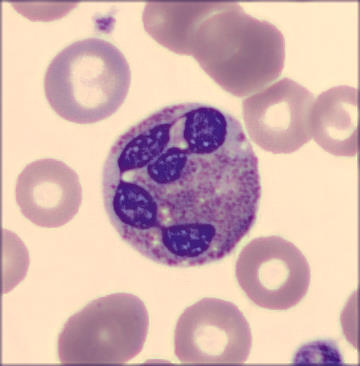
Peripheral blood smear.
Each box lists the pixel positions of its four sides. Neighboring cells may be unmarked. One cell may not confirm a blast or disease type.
Eosinophil: left=100, top=101, right=262, bottom=269
Eosinophil: left=283, top=337, right=351, bottom=365